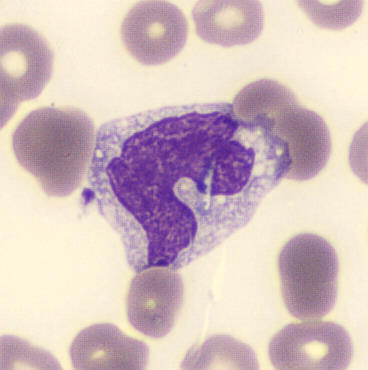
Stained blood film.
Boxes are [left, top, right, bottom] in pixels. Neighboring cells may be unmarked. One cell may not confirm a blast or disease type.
[88, 98, 287, 274]: monocyte